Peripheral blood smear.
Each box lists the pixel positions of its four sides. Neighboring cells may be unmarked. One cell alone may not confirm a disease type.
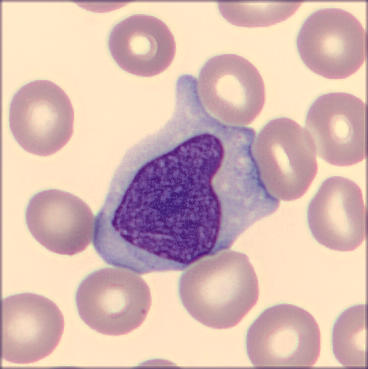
Hyperbasophilic/activated lymphocyte: left=92, top=81, right=274, bottom=276